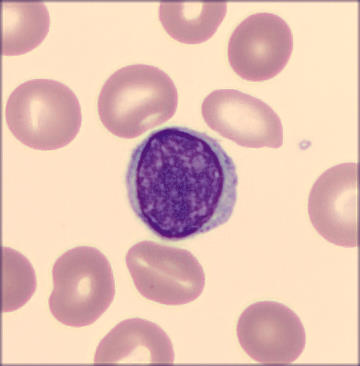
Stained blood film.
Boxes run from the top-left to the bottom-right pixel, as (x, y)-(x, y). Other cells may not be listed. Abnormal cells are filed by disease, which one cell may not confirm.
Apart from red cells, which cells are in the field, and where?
Chronic lymphocytic leukemia cell: (125, 125)-(238, 240)